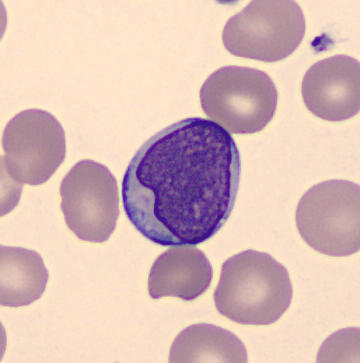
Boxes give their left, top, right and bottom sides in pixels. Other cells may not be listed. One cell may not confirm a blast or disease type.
Stained blood film.
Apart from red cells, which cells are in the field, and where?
Hyperbasophilic/activated lymphocyte: left=120, top=116, right=243, bottom=246